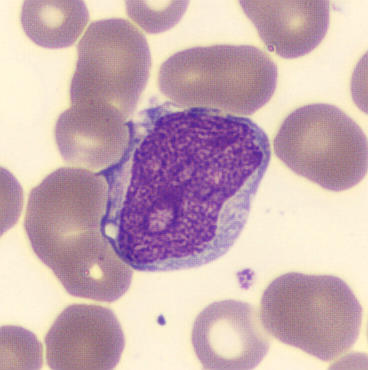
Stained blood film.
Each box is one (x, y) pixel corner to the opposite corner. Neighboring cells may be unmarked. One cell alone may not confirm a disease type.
(96, 100) to (272, 273): monoblast or myeloblast (labeled differently on repeated readings)